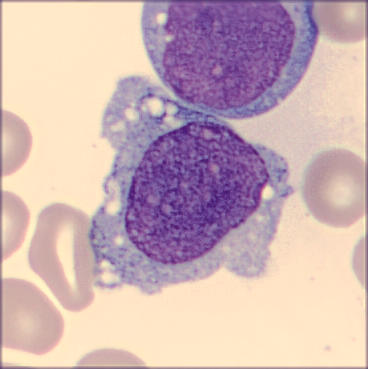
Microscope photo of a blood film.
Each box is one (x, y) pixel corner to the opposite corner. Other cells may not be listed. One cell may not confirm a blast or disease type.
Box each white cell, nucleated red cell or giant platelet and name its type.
Monoblast: (89, 75) to (289, 295)
Monoblast: (139, 0) to (320, 123)